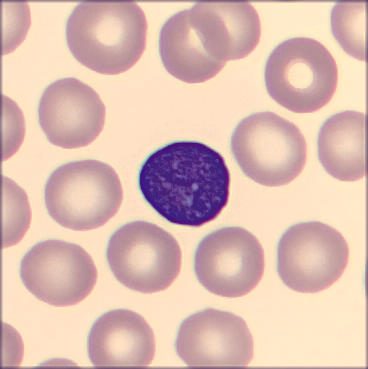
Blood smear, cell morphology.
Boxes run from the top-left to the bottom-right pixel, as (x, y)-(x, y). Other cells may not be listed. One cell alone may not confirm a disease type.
Follicular lymphoma cell: (136, 137)-(231, 227)